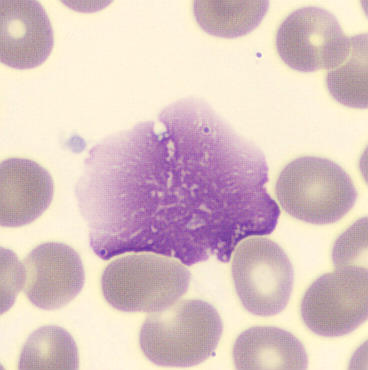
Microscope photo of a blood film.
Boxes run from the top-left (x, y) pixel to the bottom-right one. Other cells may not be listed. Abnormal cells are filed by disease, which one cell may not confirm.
Lysed cell: (80, 102) to (275, 269)